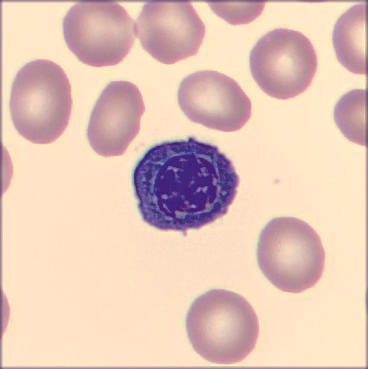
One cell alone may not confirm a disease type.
Microscope photo of a blood film.
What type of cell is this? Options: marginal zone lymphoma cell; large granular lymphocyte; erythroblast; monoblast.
Erythroblast.